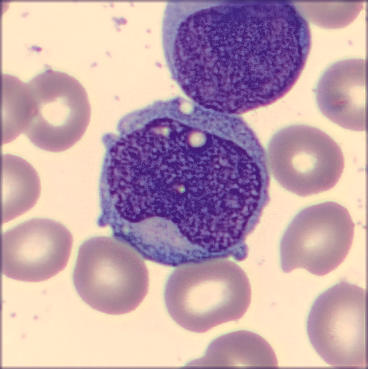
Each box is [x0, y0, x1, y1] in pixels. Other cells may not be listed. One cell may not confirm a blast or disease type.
Peripheral blood smear.
Monoblast: [95, 94, 272, 267]
Monoblast: [158, 0, 313, 117]